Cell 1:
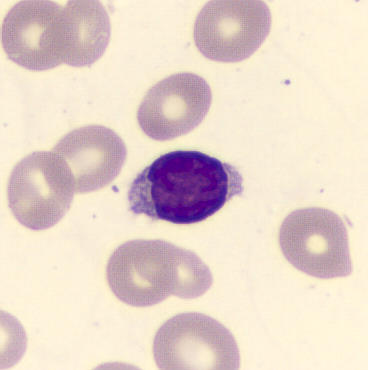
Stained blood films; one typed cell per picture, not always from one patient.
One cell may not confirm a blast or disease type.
Lymphocyte.
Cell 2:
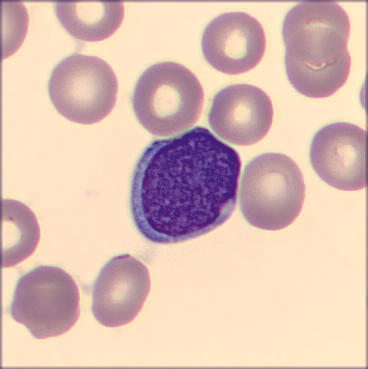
Lymphocyte.
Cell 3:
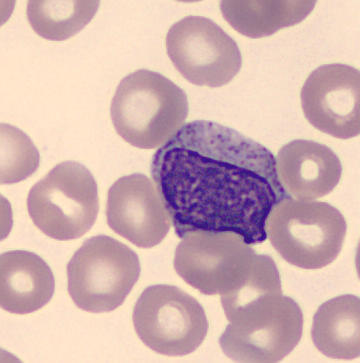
Myelocyte.
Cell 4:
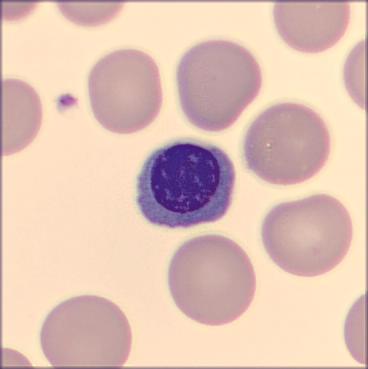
Erythroblast.